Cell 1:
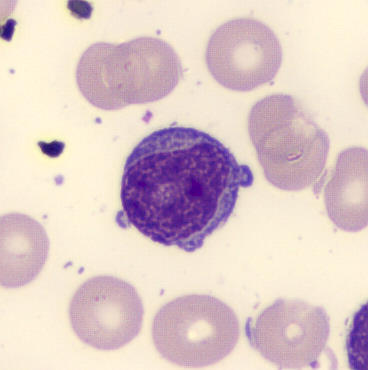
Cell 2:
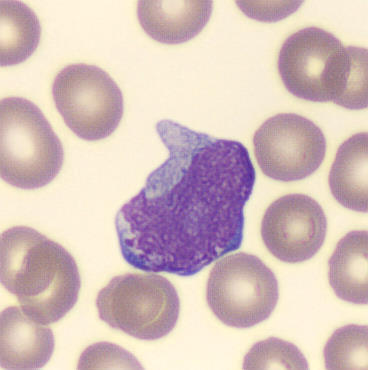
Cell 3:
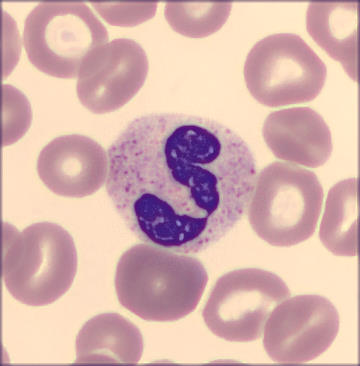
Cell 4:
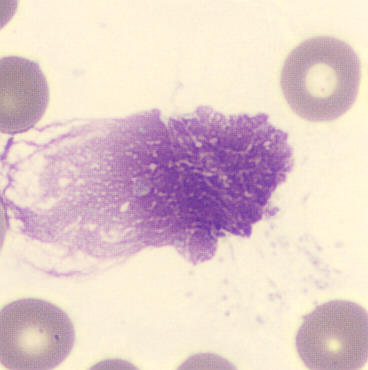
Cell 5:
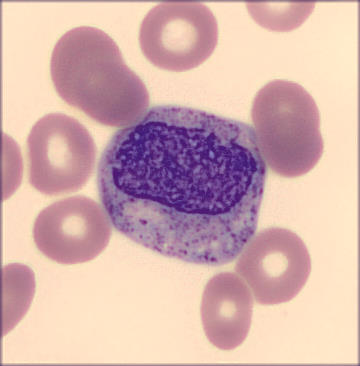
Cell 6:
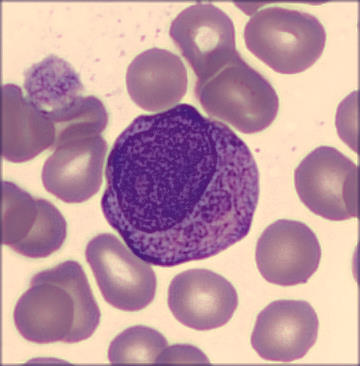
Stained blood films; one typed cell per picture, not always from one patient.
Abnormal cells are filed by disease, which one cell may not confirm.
Cell 1: lymphoblast
Cell 2: undifferentiated blast
Cell 3: neutrophil
Cell 4: lysed cell
Cell 5: myelocyte
Cell 6: acute promyelocytic leukemia (AML-M3) cell